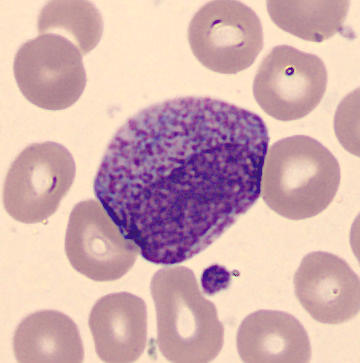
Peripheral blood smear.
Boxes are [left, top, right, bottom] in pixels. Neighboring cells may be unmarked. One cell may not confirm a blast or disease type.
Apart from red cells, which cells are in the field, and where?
Promyelocyte: [91, 92, 270, 266]